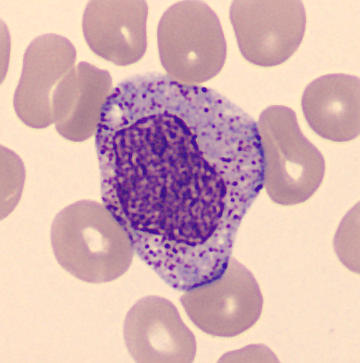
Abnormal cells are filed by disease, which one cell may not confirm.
Peripheral blood smear.
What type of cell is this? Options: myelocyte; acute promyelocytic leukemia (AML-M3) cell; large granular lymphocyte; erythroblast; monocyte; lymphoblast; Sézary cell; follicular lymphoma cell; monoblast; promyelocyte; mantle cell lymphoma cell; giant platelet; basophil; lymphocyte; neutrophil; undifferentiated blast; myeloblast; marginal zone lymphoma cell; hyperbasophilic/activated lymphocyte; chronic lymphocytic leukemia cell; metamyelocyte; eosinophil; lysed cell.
Promyelocyte.